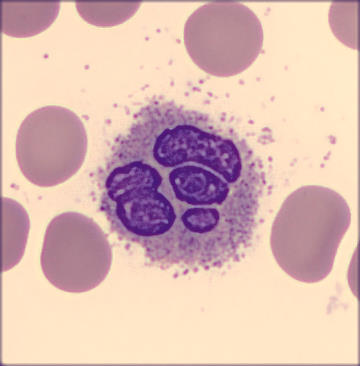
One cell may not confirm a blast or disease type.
Blood smear, cell morphology.
Cell type: lysed cell.